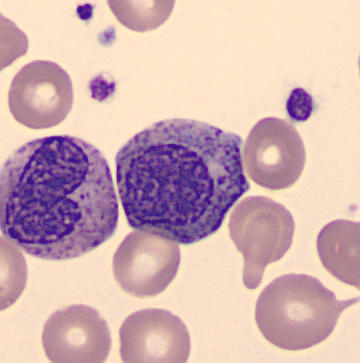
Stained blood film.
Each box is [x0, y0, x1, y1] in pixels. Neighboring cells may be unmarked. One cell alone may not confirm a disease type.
Metamyelocyte: [1, 105, 103, 277]
Myelocyte: [112, 114, 247, 247]